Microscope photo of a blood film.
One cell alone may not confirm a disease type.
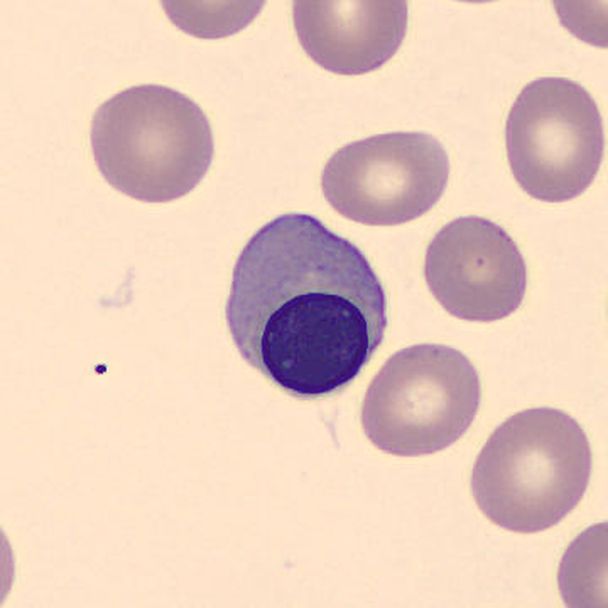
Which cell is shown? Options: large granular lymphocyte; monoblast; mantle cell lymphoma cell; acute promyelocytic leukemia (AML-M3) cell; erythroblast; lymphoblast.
This is an erythroblast.